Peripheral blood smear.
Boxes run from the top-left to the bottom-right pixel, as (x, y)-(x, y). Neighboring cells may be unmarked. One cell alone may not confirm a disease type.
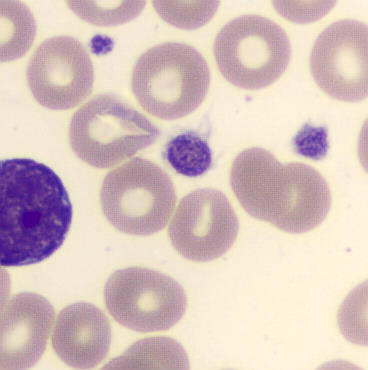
(146, 95)-(220, 207): giant platelet